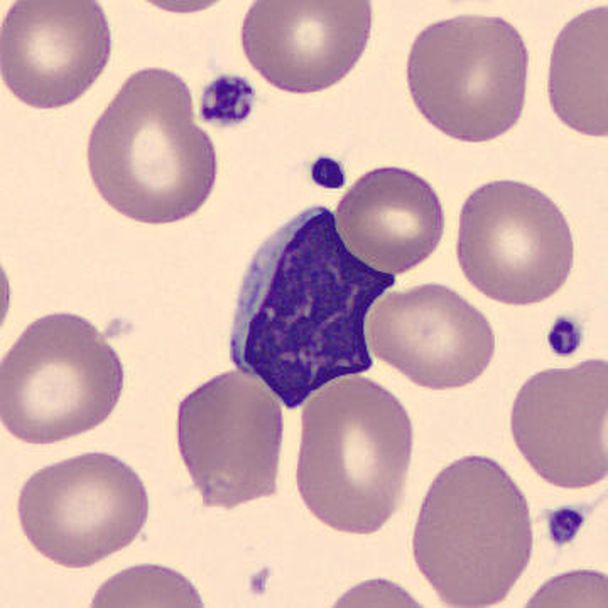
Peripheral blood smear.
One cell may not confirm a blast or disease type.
Cell type: chronic lymphocytic leukemia cell.